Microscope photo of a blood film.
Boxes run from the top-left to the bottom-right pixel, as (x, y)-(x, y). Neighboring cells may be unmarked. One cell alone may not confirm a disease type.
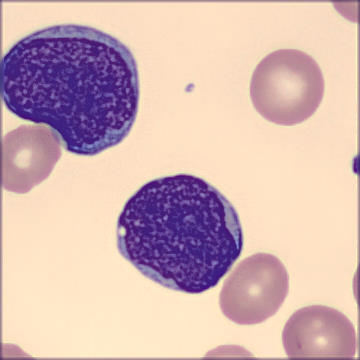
Undifferentiated blast: (1, 21)-(143, 156)
Undifferentiated blast: (115, 169)-(244, 295)